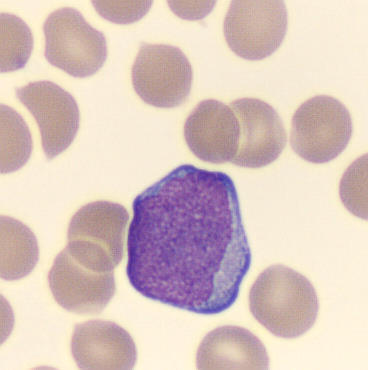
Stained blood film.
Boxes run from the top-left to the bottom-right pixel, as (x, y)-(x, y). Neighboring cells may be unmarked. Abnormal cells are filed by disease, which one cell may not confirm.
(124, 161)-(255, 315): undifferentiated blast